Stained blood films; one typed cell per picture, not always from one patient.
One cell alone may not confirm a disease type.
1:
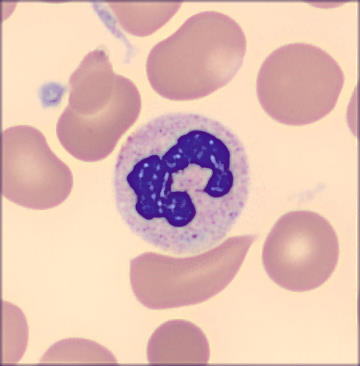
Neutrophil.
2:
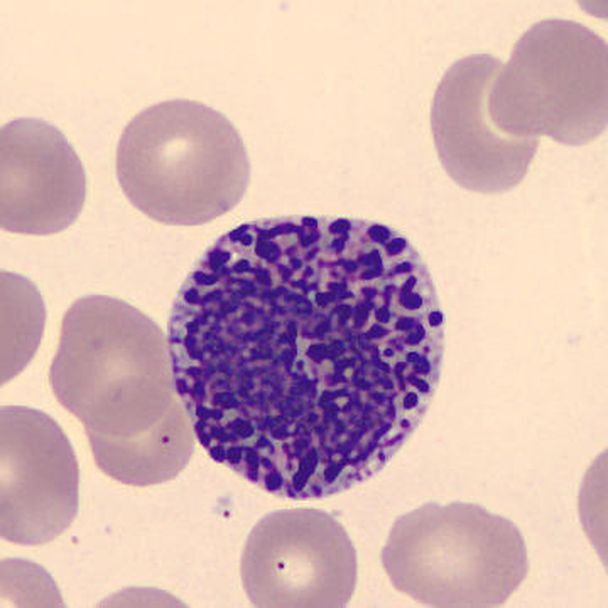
Basophil.
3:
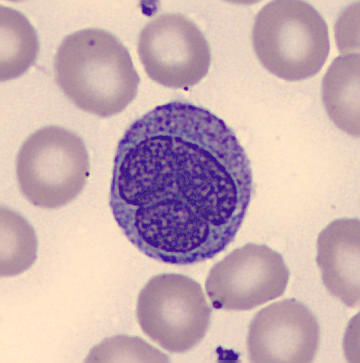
Monoblast.
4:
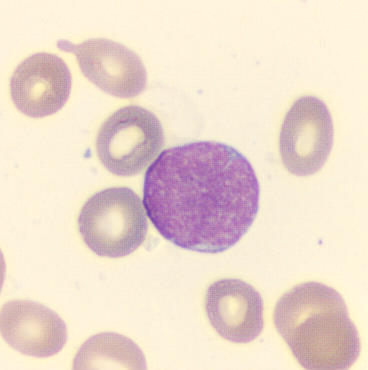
Lymphoblast.
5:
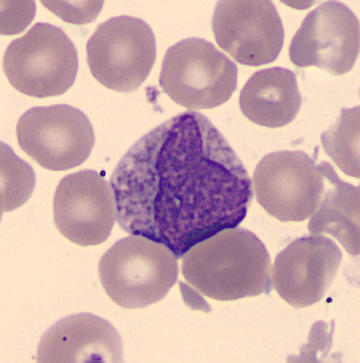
Myelocyte.
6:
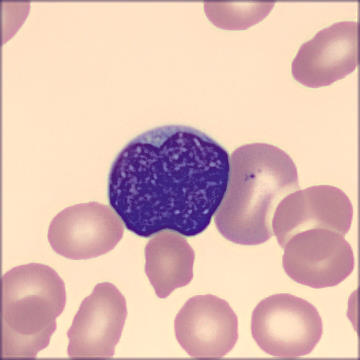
Undifferentiated blast.